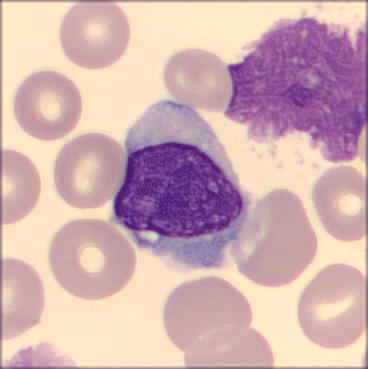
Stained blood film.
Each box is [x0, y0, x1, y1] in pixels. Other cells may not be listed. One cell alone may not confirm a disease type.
Chronic lymphocytic leukemia cell: [109, 99, 247, 274]
Lysed cell: [214, 12, 368, 154]